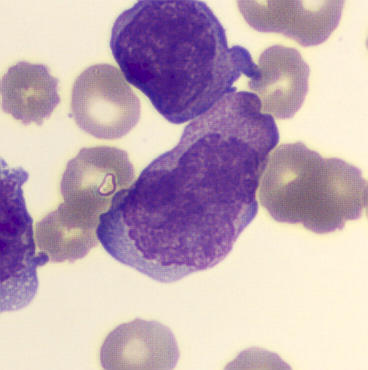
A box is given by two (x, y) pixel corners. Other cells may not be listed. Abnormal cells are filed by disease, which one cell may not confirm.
Blood smear, cell morphology.
Acute promyelocytic leukemia (AML-M3) cell: (93, 0)-(236, 116)
Acute promyelocytic leukemia (AML-M3) cell: (97, 98)-(275, 286)